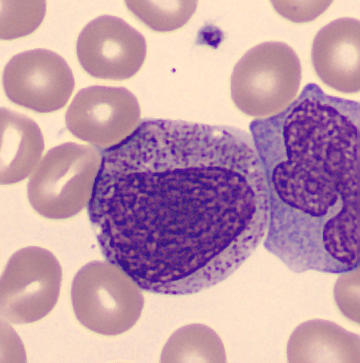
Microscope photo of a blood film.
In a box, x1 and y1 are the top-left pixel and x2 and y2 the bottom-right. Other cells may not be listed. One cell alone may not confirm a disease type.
Promyelocyte: x1=84 y1=115 x2=270 y2=296